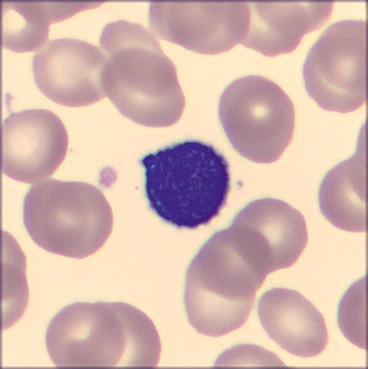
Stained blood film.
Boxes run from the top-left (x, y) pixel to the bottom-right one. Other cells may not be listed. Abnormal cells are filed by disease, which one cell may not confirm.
(138, 136) to (231, 228): lymphocyte